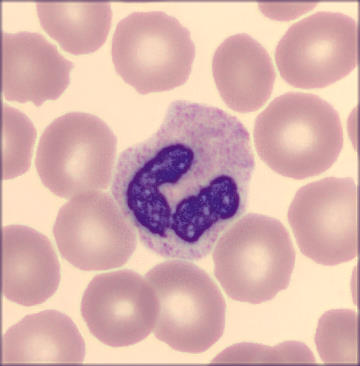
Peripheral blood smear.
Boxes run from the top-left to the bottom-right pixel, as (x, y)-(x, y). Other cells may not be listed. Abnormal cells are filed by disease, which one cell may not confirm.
(113, 101)-(254, 261): neutrophil